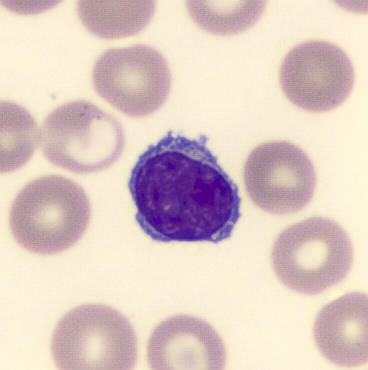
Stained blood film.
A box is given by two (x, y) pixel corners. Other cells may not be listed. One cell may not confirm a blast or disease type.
Lymphocyte: (127, 129)-(242, 246)